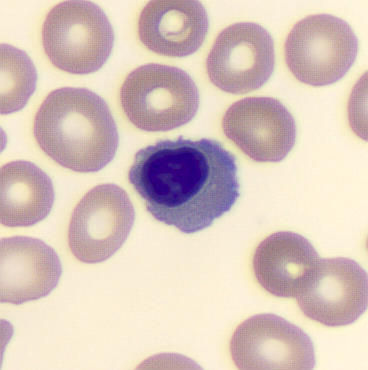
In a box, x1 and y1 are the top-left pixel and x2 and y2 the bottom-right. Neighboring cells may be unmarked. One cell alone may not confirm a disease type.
Microscope photo of a blood film.
x1=128 y1=134 x2=242 y2=233: erythroblast